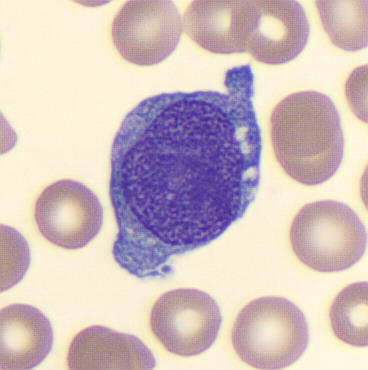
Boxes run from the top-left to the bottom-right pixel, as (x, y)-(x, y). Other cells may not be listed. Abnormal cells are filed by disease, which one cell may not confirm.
Microscope photo of a blood film.
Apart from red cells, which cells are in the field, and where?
Monoblast: (104, 79)-(263, 283)